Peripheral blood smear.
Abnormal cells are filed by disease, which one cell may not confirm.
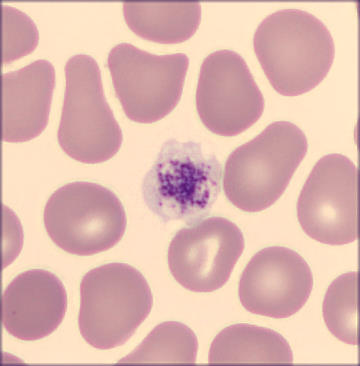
Cell type: giant platelet.